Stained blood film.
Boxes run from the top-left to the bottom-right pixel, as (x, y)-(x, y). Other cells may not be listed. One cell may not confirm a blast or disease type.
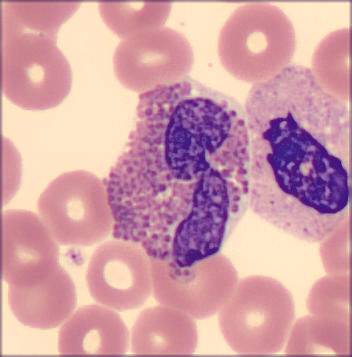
Eosinophil: (105, 77)-(249, 282)
Eosinophil: (244, 66)-(350, 242)